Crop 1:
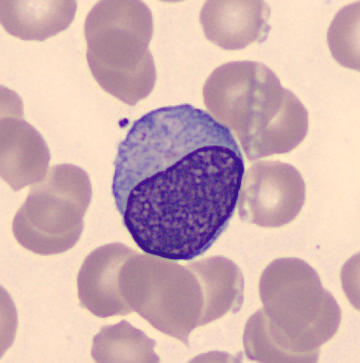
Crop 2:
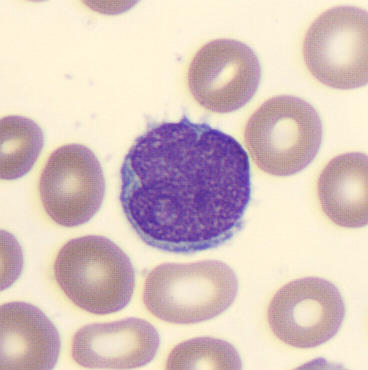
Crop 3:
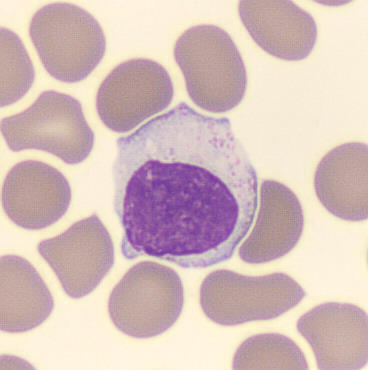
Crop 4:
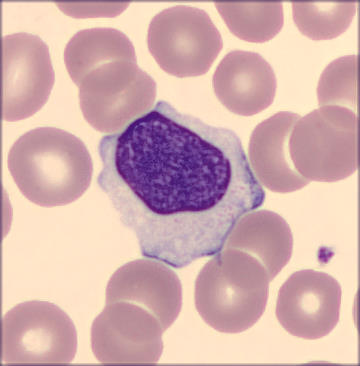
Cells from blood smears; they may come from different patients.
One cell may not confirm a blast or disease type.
Crop 1: hyperbasophilic/activated lymphocyte
Crop 2: mantle cell lymphoma cell
Crop 3: large granular lymphocyte
Crop 4: large granular lymphocyte